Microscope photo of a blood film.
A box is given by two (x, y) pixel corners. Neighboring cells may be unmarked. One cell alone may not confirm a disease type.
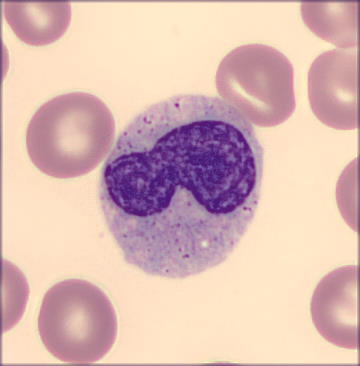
Monocyte: (97, 91)-(265, 280)